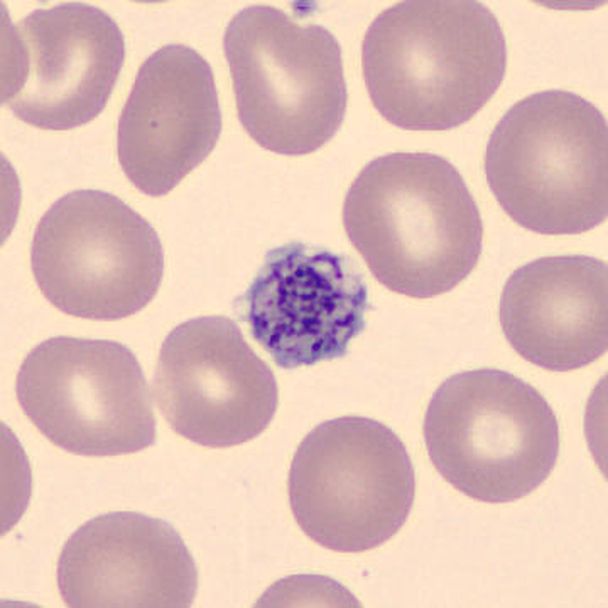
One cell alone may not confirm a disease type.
Stained blood film.
Cell type: giant platelet.